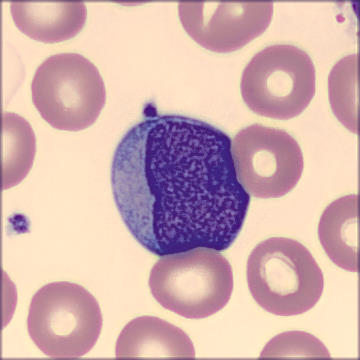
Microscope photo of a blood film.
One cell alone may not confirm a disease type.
The cell is a myeloblast.